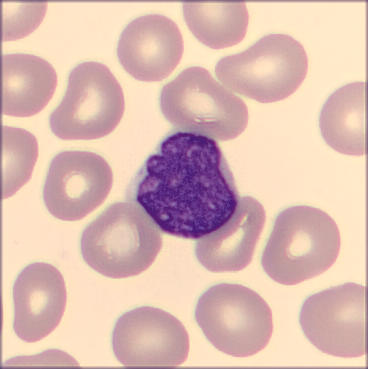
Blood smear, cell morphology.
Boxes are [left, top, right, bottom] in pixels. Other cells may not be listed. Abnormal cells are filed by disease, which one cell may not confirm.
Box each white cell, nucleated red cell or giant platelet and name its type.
Chronic lymphocytic leukemia cell: [126, 127, 241, 240]